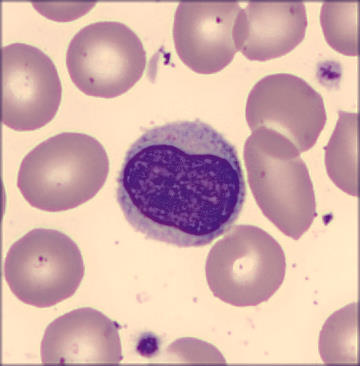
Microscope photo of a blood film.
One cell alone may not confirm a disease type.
Large granular lymphocyte.